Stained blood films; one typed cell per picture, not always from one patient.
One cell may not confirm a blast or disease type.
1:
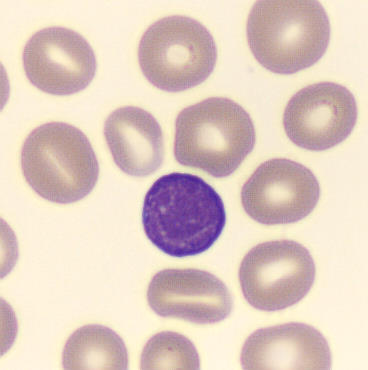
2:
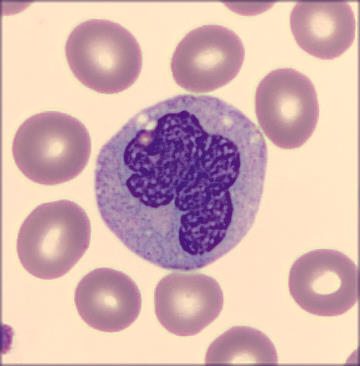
1: follicular lymphoma cell
2: monocyte